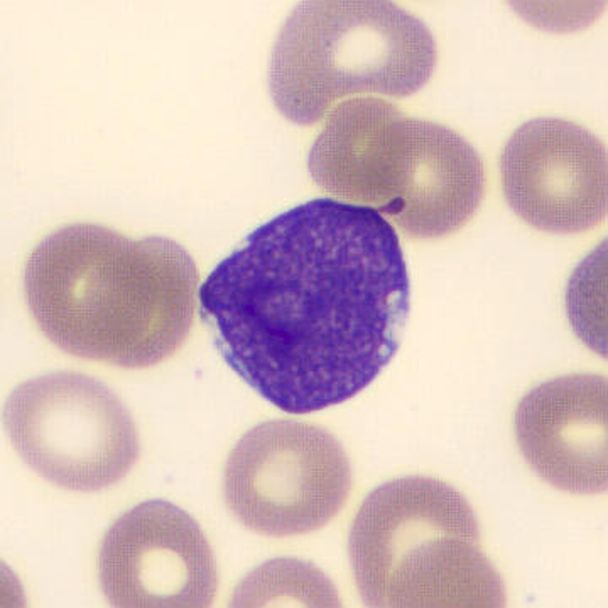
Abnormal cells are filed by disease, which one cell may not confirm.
Blood smear, cell morphology.
The cell is an undifferentiated blast.